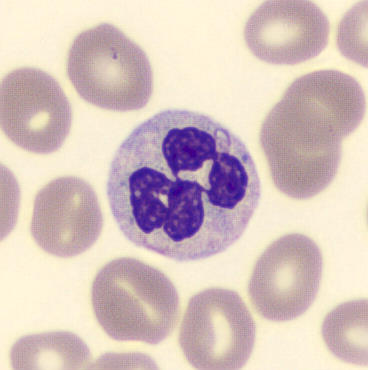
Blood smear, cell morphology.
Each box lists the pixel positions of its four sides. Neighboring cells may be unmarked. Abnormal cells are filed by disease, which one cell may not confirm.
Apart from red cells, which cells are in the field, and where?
Neutrophil: left=104, top=104, right=262, bottom=262